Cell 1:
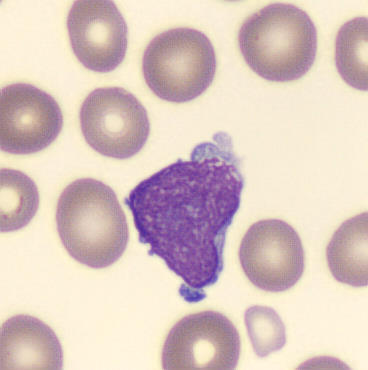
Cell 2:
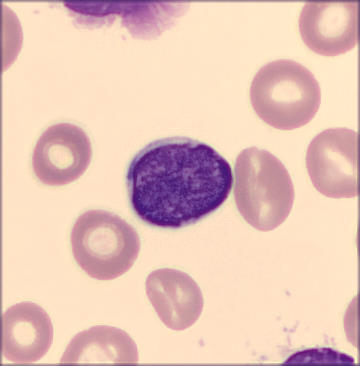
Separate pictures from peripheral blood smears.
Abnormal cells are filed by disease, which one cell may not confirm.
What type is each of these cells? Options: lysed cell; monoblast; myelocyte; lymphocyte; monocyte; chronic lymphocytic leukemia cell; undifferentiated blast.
Cell 1: undifferentiated blast
Cell 2: chronic lymphocytic leukemia cell